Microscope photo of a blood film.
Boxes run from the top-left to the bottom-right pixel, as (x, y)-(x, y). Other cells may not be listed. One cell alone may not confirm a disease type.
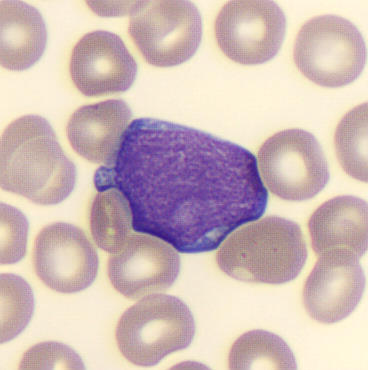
(95, 112)-(268, 256): undifferentiated blast